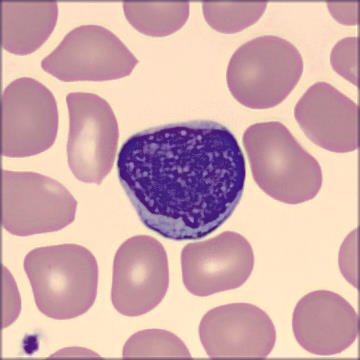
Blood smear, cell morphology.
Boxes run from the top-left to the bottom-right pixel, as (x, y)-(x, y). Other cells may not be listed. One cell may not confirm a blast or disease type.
Chronic lymphocytic leukemia cell: (117, 117)-(248, 242)